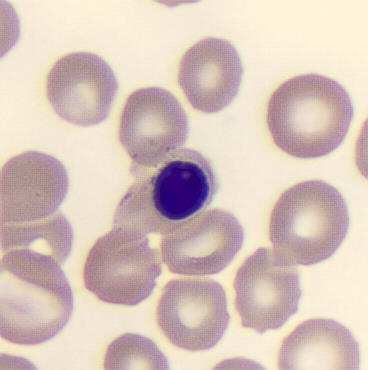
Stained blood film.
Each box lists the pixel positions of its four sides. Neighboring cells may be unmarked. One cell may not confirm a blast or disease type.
Erythroblast: left=117, top=144, right=220, bottom=236